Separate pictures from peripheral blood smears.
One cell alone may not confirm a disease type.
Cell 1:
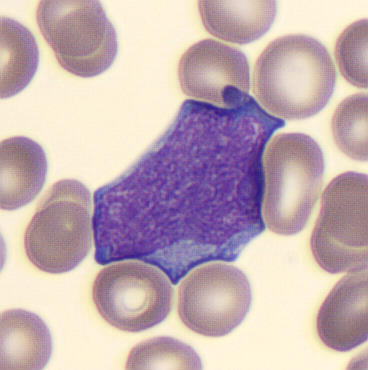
Myeloblast.
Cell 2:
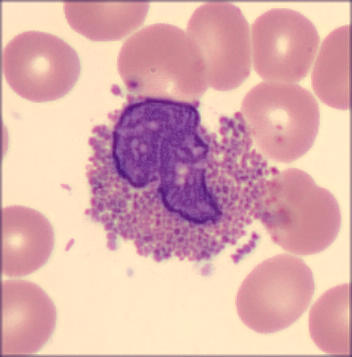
Eosinophil.
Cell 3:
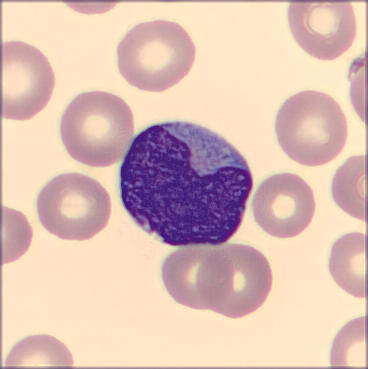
Lymphoblast.
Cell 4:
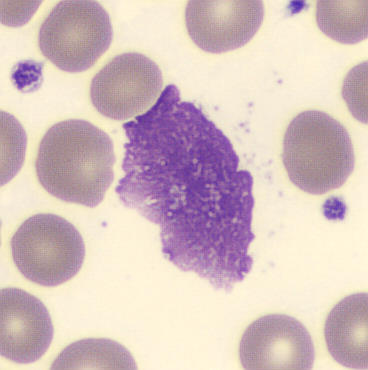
Lysed cell.
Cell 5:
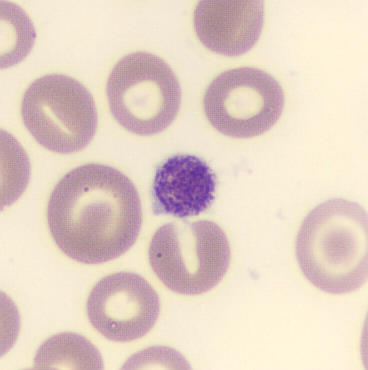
Giant platelet.
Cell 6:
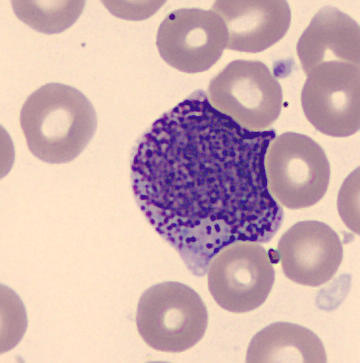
Basophil.
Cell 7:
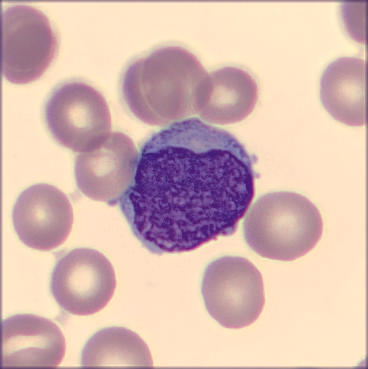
Undifferentiated blast.
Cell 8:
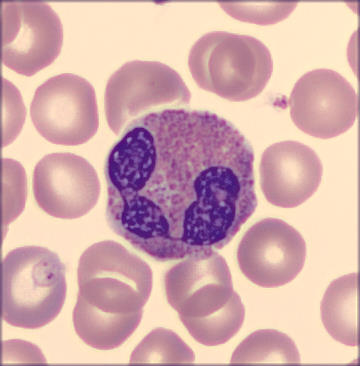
Eosinophil.